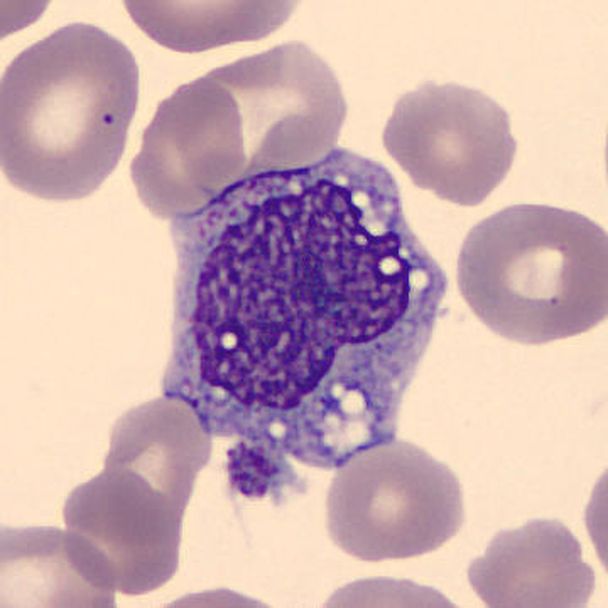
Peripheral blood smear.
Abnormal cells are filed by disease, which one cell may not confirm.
The cell is a monocyte.